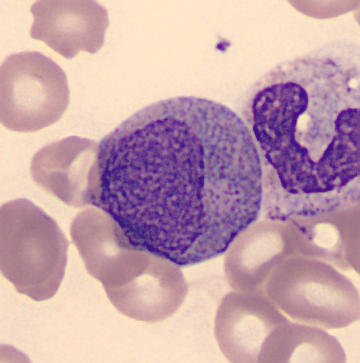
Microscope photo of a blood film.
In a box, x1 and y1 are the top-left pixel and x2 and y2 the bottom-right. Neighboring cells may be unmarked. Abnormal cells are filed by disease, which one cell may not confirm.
Promyelocyte: x1=87 y1=94 x2=262 y2=267